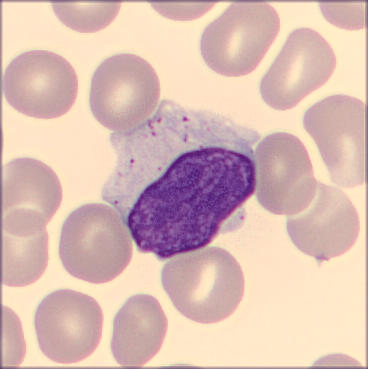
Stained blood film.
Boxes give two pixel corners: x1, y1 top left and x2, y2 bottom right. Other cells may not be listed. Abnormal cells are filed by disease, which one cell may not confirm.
Large granular lymphocyte: x1=99 y1=100 x2=257 y2=261